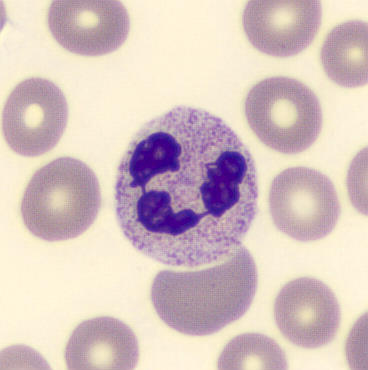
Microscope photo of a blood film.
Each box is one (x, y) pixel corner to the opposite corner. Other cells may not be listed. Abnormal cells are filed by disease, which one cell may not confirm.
(112, 103) to (261, 269): neutrophil